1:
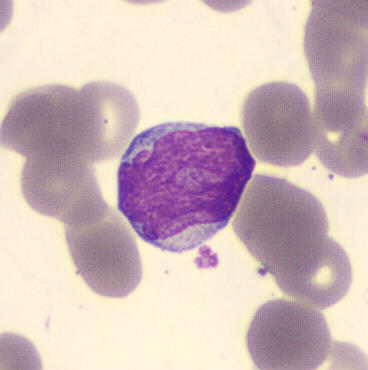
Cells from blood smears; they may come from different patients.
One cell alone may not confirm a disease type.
Undifferentiated blast.
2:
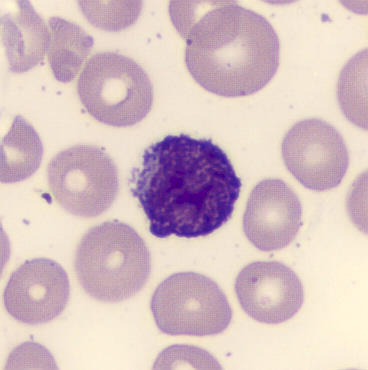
Lymphoblast.
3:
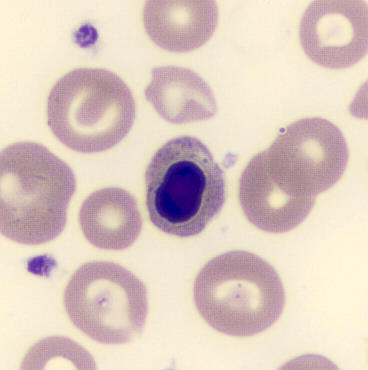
Erythroblast.